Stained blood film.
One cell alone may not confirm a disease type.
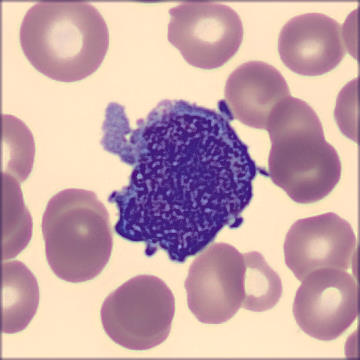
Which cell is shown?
Acute promyelocytic leukemia (AML-M3) cell.